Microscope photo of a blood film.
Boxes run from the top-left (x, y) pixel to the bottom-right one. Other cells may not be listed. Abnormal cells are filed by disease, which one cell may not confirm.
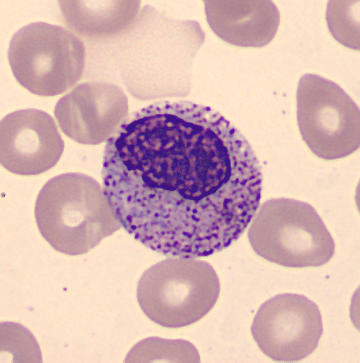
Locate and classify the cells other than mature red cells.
Metamyelocyte: (100, 97) to (263, 258)